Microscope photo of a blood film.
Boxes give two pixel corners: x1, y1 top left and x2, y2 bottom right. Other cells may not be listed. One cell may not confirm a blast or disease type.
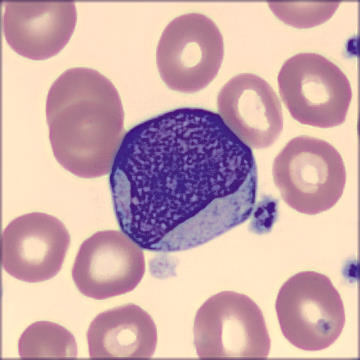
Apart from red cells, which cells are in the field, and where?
Myeloblast: x1=107 y1=106 x2=259 y2=253